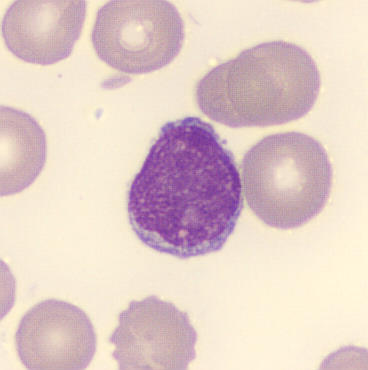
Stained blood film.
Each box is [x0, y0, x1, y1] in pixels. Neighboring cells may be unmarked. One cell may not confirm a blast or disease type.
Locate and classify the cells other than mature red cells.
Marginal zone lymphoma cell: [125, 115, 245, 262]